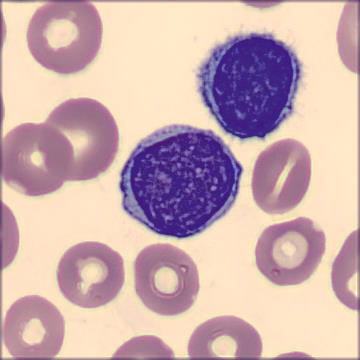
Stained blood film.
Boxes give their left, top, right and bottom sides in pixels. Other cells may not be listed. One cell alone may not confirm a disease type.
left=119, top=122, right=243, bottom=240: lymphocyte
left=196, top=29, right=305, bottom=141: lymphocyte